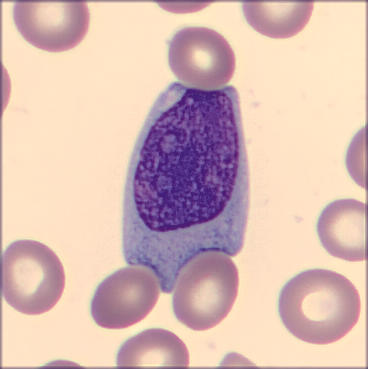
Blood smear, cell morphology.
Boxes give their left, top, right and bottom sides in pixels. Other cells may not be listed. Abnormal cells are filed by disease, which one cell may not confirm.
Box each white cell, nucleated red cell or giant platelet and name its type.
Lymphocyte: left=119, top=79, right=252, bottom=294